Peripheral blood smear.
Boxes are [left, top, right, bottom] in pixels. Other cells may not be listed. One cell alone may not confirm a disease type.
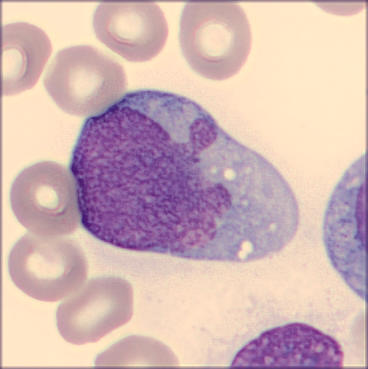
Monoblast: [68, 86, 297, 266]
Monoblast: [319, 143, 366, 308]